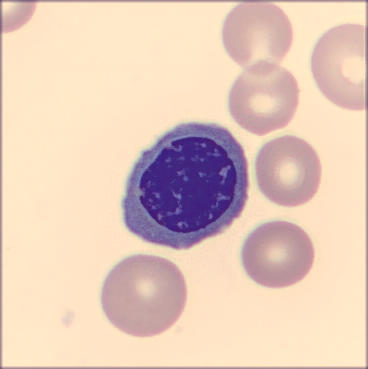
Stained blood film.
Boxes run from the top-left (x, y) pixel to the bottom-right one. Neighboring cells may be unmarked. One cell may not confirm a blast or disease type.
Erythroblast: (121, 119) to (251, 251)